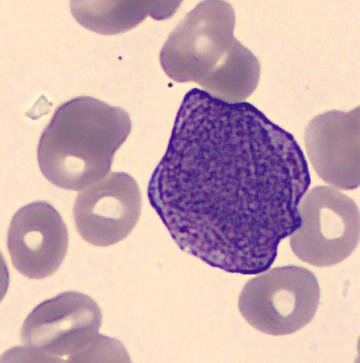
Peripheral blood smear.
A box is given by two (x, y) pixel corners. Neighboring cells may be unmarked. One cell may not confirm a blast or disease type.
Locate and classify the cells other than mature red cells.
Acute promyelocytic leukemia (AML-M3) cell: (146, 88)-(309, 276)